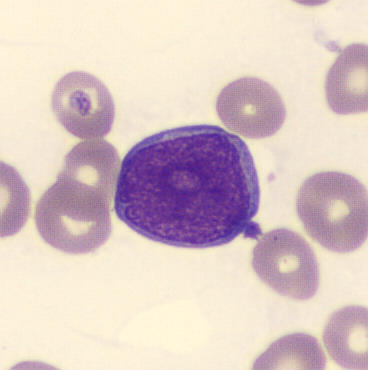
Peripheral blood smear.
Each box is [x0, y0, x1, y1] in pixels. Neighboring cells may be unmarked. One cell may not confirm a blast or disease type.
[113, 122, 262, 250]: myeloblast